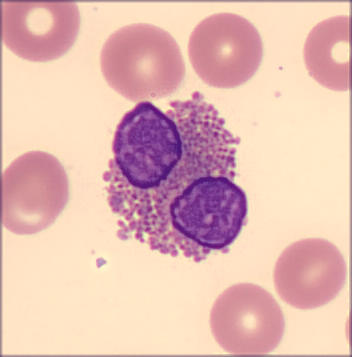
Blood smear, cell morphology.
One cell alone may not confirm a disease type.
Eosinophil.